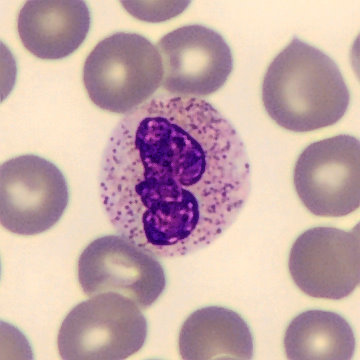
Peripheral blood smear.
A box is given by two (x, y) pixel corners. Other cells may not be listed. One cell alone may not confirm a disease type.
(95, 93)-(254, 260): neutrophil